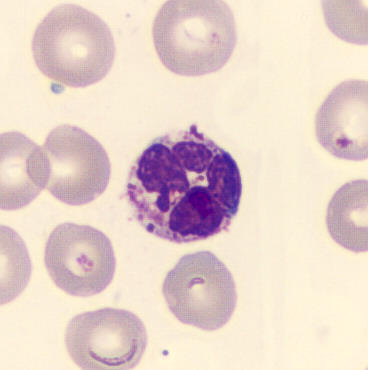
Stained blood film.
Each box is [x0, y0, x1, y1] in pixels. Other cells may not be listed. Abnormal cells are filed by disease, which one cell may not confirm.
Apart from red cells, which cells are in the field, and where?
Basophil: [124, 124, 244, 249]